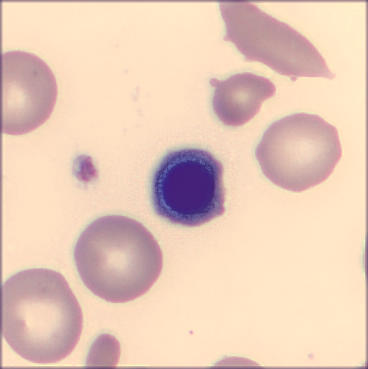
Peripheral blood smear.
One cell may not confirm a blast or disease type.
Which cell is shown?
This is an erythroblast.